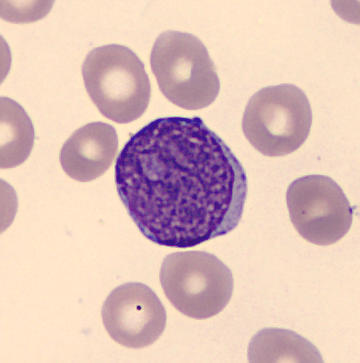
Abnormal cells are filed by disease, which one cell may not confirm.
Stained blood film.
The cell is a lymphoblast.